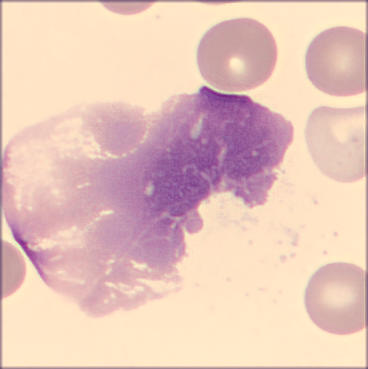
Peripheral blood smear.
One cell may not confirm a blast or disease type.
Classified as a lysed cell.